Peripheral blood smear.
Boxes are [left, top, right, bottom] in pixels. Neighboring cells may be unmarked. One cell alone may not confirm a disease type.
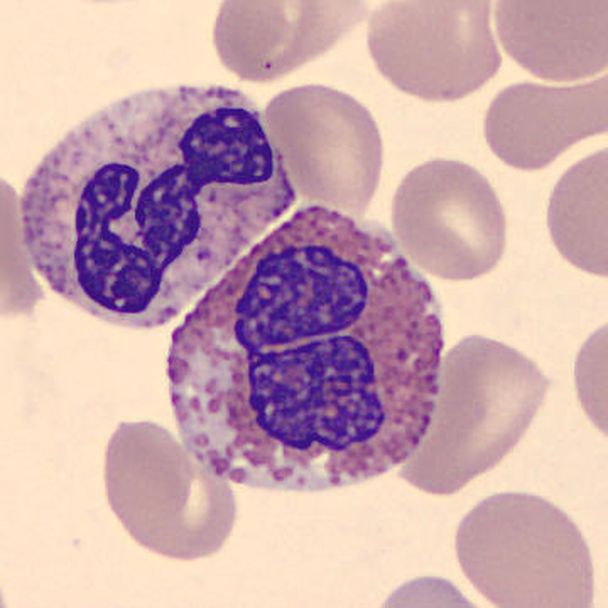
Neutrophil: [21, 80, 293, 334]
Eosinophil: [189, 220, 473, 484]